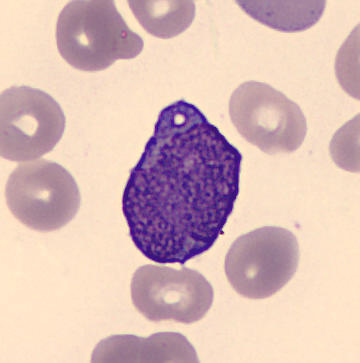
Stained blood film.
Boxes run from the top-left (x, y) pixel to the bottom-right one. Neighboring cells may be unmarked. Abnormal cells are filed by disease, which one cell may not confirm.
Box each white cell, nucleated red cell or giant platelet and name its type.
Acute promyelocytic leukemia (AML-M3) cell: (120, 100) to (244, 265)